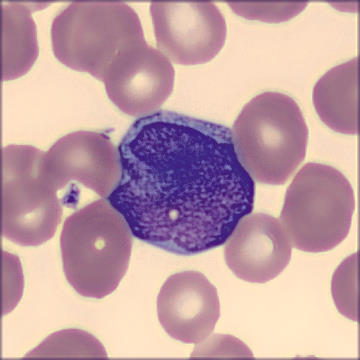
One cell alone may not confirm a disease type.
Stained blood film.
Classified as a myeloblast.